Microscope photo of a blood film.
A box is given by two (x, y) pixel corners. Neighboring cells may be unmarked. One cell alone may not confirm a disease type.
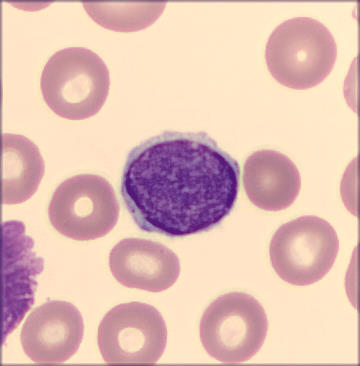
Chronic lymphocytic leukemia cell: (120, 129)-(240, 238)